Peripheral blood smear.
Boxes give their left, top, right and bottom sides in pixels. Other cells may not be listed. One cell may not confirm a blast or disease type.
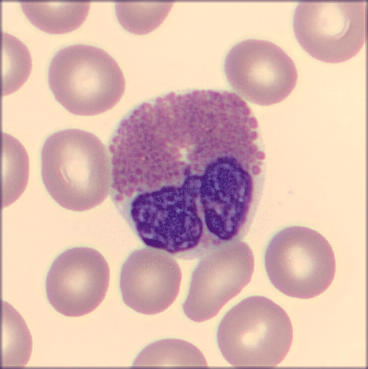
Eosinophil: left=105, top=86, right=265, bottom=259